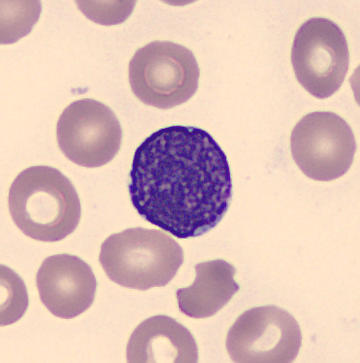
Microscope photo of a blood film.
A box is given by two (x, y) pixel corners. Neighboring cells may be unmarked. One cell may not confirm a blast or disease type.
Lymphoblast: (126, 122)-(234, 240)